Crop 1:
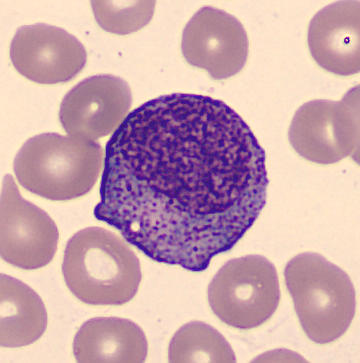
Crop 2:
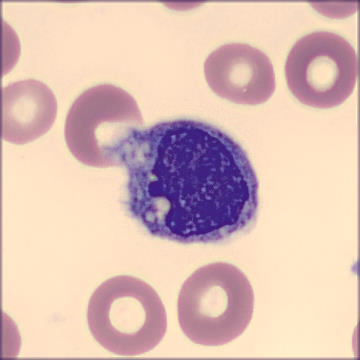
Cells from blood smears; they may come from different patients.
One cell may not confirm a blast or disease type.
Crop 1: promyelocyte
Crop 2: monocyte